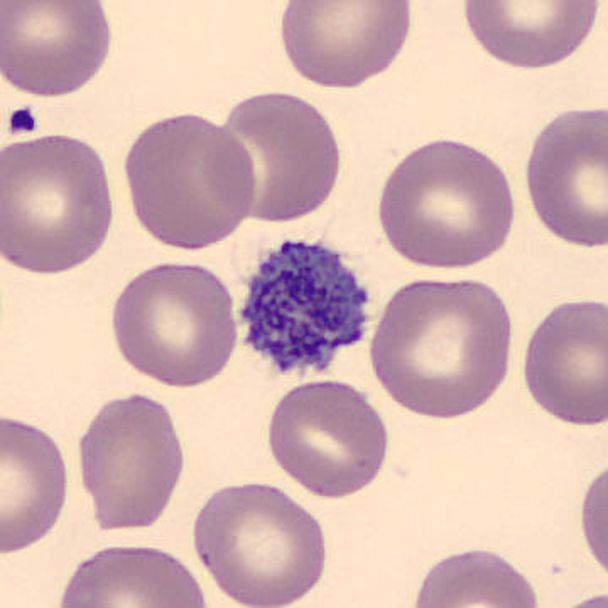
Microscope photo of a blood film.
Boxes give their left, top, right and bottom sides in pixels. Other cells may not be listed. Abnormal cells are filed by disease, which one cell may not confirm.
left=238, top=237, right=370, bottom=379: giant platelet